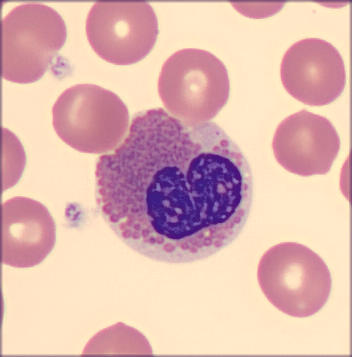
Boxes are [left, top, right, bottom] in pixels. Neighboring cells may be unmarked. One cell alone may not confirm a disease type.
Stained blood film.
[93, 108, 254, 266]: eosinophil